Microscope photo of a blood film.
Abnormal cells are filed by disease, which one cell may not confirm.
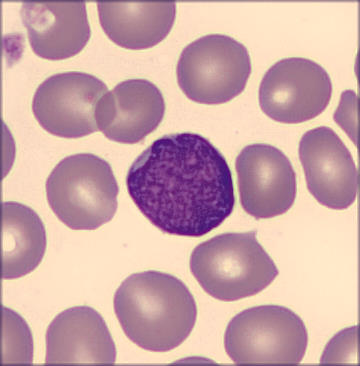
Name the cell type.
Follicular lymphoma cell.